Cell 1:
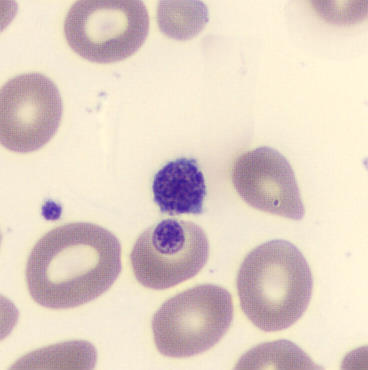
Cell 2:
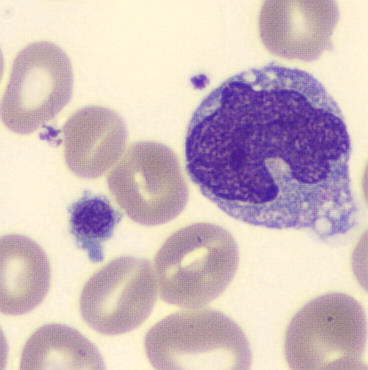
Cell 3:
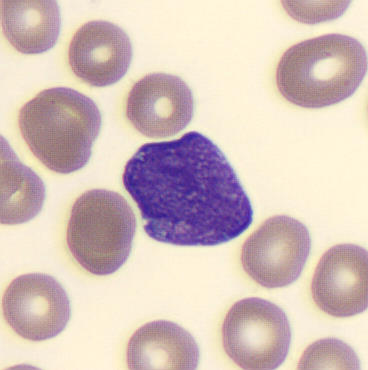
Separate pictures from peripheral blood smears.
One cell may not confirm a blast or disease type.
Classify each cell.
Cell 1: giant platelet
Cell 2: monocyte
Cell 3: undifferentiated blast